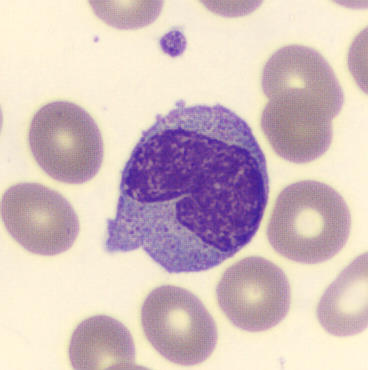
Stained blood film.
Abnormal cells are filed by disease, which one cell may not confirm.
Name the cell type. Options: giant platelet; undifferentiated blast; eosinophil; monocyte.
The cell is a monocyte.